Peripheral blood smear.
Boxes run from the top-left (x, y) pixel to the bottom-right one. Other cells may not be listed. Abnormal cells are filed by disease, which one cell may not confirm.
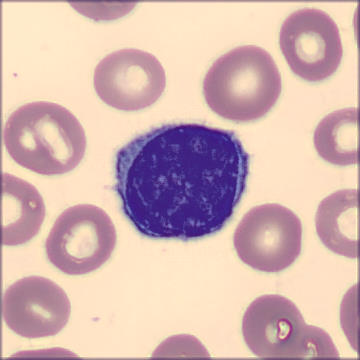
Mantle cell lymphoma cell: (113, 119) to (252, 244)